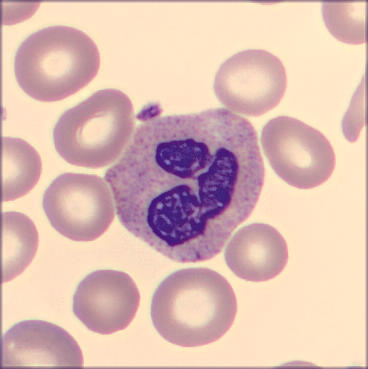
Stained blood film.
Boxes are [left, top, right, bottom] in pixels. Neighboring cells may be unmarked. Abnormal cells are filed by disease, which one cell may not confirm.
[105, 108, 265, 264]: neutrophil